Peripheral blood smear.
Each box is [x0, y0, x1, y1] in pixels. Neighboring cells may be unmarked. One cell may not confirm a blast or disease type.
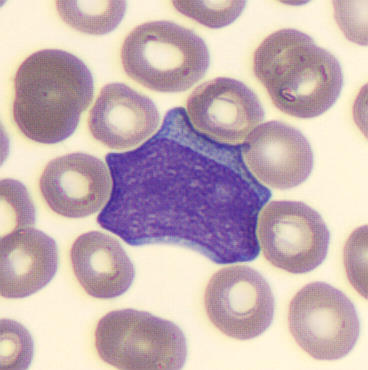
Undifferentiated blast: [96, 96, 278, 272]